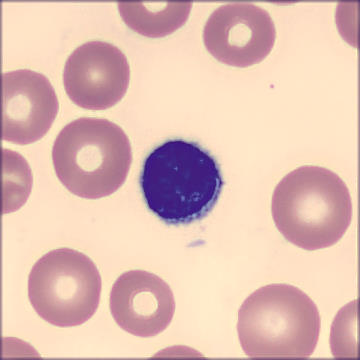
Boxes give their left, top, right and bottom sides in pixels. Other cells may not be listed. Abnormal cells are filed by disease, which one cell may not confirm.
Peripheral blood smear.
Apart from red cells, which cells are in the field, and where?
Chronic lymphocytic leukemia cell: left=139, top=135, right=224, bottom=226